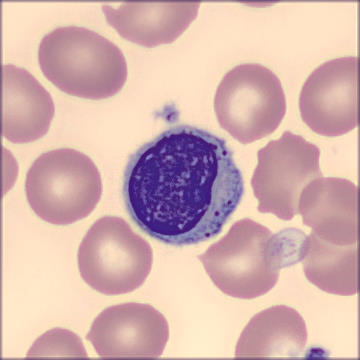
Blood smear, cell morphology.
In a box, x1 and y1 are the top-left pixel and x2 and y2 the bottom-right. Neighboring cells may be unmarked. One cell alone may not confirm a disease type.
Large granular lymphocyte: x1=121 y1=122 x2=244 y2=247